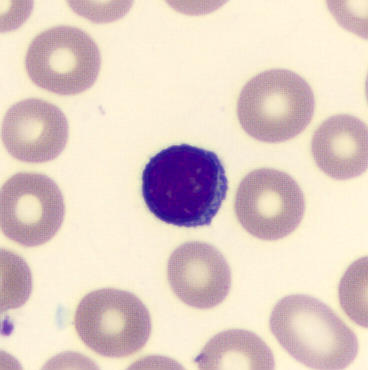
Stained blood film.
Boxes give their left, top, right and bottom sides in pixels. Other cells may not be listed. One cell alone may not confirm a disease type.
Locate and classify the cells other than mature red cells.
Lymphocyte: left=137, top=138, right=229, bottom=229